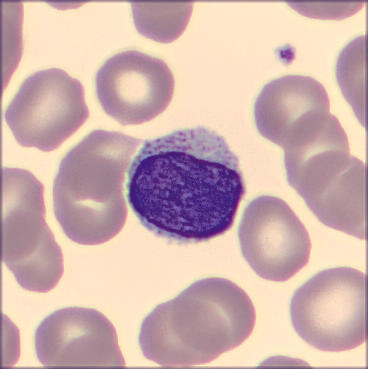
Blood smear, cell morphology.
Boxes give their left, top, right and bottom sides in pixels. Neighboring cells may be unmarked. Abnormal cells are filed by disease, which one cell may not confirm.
Large granular lymphocyte: left=126, top=125, right=245, bottom=244